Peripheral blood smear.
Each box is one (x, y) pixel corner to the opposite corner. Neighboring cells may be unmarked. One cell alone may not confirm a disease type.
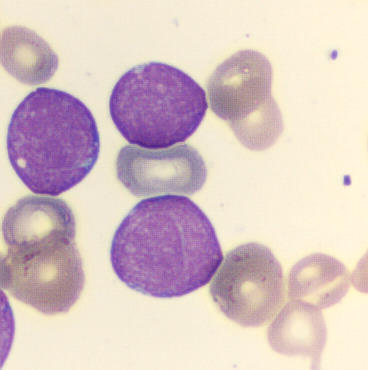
3 cells are marked: lymphoblast (3).
Lymphoblast: (5, 86) to (102, 196)
Lymphoblast: (108, 59) to (207, 147)
Lymphoblast: (109, 192) to (224, 300)